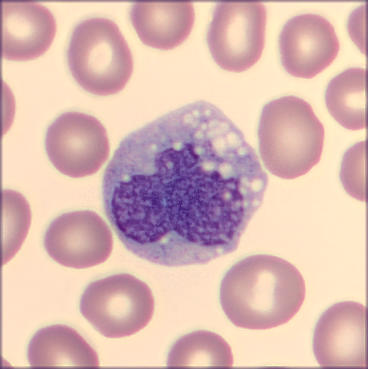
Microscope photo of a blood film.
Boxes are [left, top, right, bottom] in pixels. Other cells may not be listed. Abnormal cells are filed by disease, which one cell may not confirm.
[100, 101, 267, 269]: monocyte